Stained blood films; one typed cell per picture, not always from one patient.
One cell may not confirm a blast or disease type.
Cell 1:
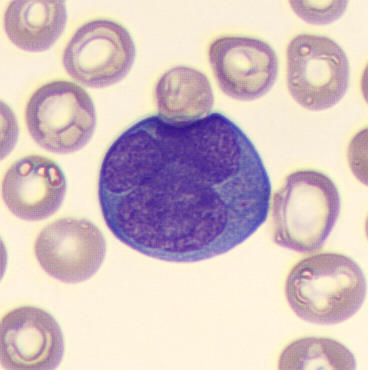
Acute promyelocytic leukemia (AML-M3) cell.
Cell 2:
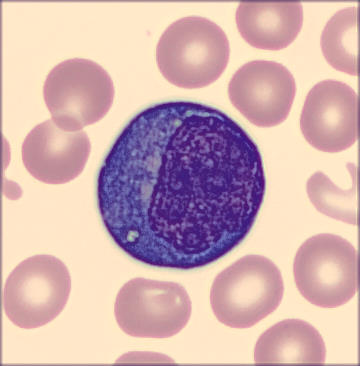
Hyperbasophilic/activated lymphocyte.
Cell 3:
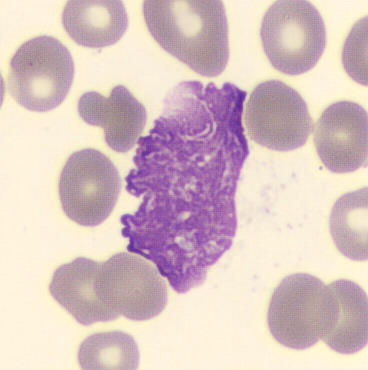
Lysed cell.
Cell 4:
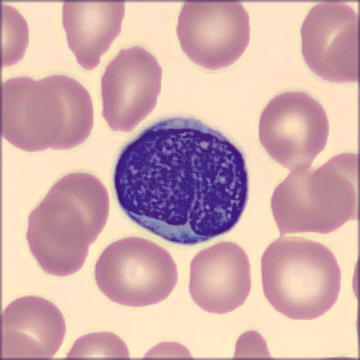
Undifferentiated blast.